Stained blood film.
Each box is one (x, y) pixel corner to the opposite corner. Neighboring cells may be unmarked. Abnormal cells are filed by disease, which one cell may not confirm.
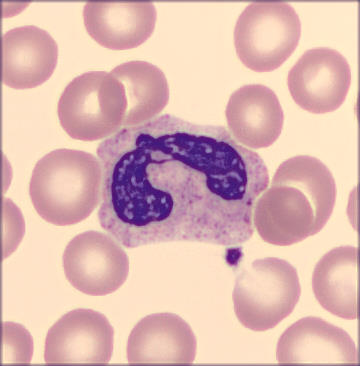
Neutrophil: (95, 112) to (268, 249)